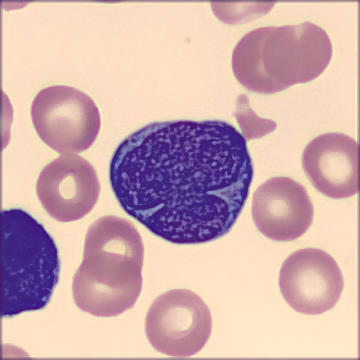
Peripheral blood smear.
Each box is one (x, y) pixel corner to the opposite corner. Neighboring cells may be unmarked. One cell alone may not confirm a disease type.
Acute promyelocytic leukemia (AML-M3) cell: (107, 115) to (257, 247)